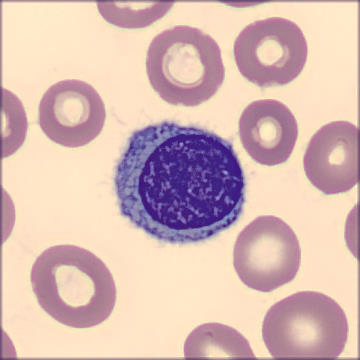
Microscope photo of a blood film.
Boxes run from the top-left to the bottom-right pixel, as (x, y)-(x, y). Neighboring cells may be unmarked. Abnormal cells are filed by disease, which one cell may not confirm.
Lymphocyte: (111, 118)-(248, 248)